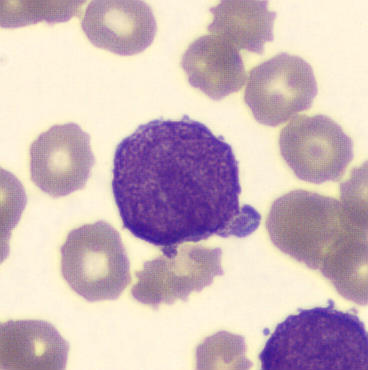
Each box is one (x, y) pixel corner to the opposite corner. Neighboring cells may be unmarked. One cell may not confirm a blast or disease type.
Peripheral blood smear.
Acute promyelocytic leukemia (AML-M3) cell: (108, 114) to (243, 246)